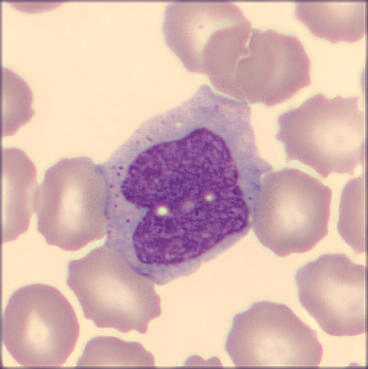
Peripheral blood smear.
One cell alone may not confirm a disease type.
Classified as a monocyte.